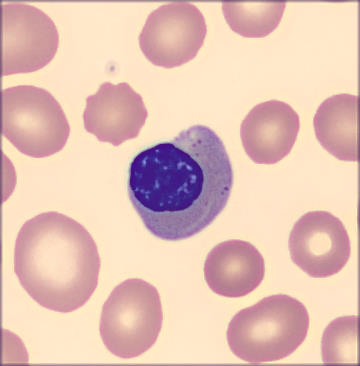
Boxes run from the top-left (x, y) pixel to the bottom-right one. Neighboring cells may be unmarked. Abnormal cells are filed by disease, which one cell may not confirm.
Stained blood film.
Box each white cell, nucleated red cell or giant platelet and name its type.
Erythroblast: (126, 123) to (234, 240)